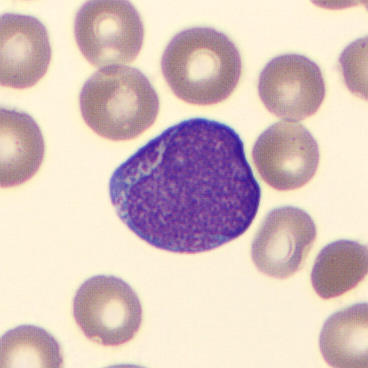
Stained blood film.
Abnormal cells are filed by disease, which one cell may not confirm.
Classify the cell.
This is a myeloblast.